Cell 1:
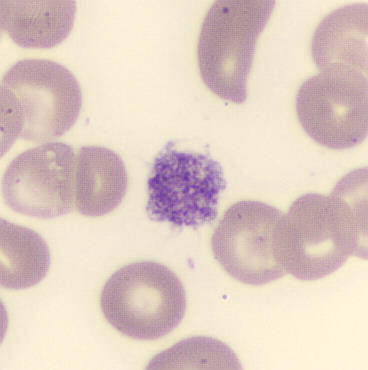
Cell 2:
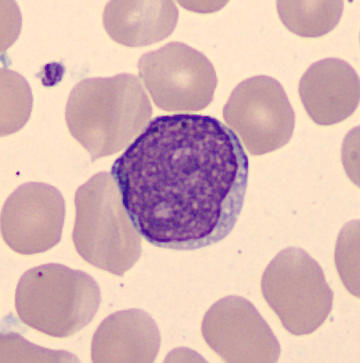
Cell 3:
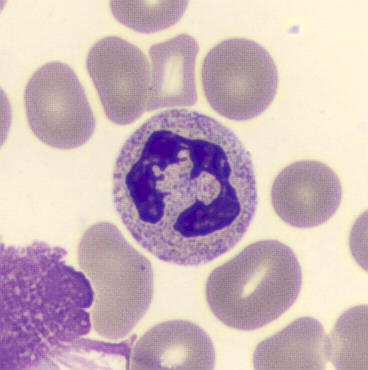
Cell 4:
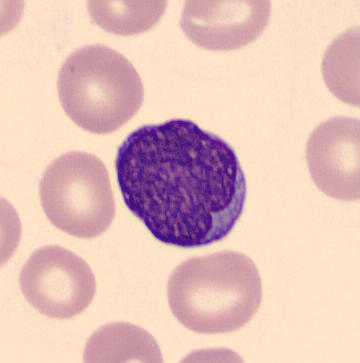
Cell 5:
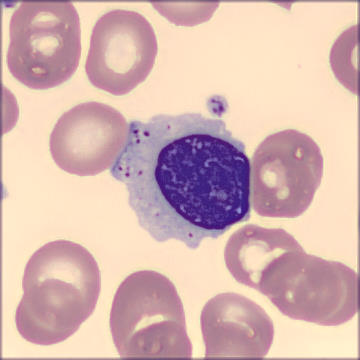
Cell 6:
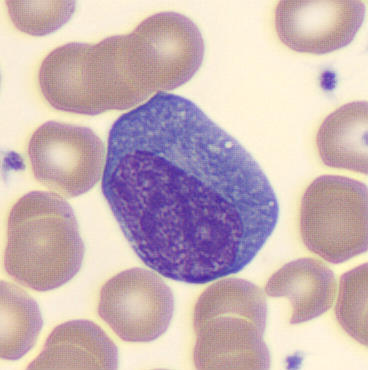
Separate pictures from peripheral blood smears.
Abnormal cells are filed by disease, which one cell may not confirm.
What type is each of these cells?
Cell 1: giant platelet
Cell 2: mantle cell lymphoma cell
Cell 3: neutrophil
Cell 4: marginal zone lymphoma cell
Cell 5: large granular lymphocyte
Cell 6: hyperbasophilic/activated lymphocyte